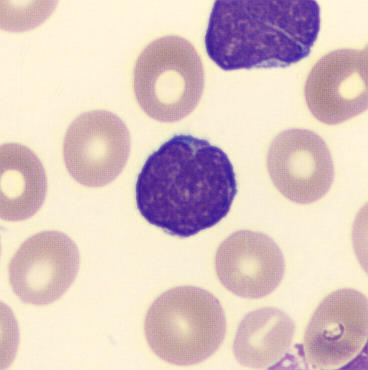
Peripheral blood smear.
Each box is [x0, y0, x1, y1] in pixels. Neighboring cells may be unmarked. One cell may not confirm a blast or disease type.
Mantle cell lymphoma cell: [133, 130, 240, 239]